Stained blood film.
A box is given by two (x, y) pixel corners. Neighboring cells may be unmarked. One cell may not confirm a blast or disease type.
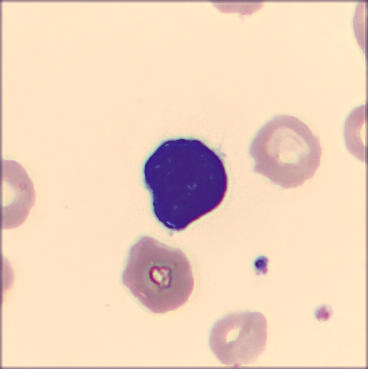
Lymphoblast: (140, 133)-(228, 232)